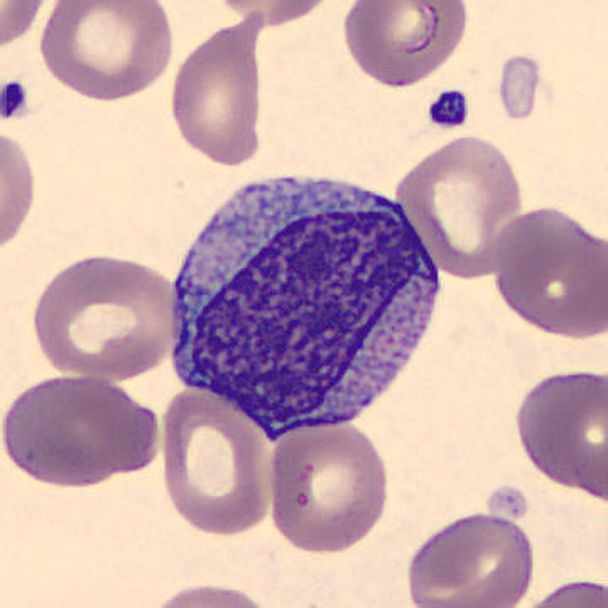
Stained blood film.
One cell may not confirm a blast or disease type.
Classified as a myelocyte.